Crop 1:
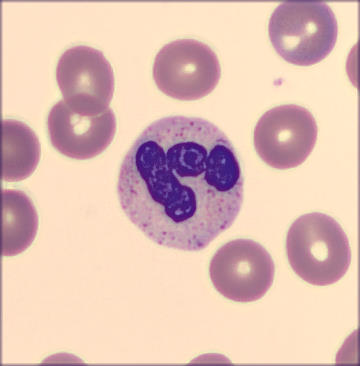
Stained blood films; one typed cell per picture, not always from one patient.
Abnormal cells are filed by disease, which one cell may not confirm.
Neutrophil.
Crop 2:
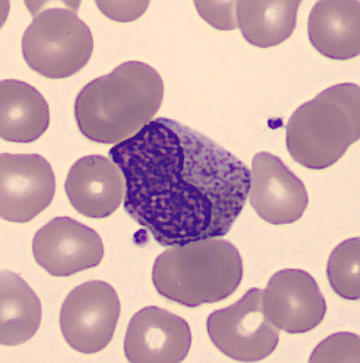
Metamyelocyte.